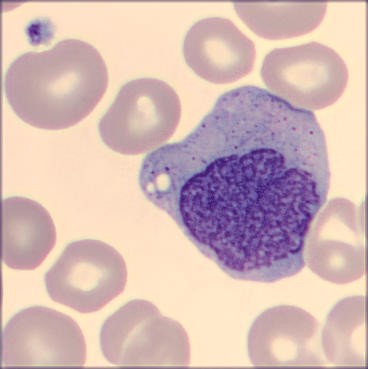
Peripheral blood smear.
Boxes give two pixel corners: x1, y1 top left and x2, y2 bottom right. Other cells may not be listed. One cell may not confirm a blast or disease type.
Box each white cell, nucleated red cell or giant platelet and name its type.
Monocyte: x1=139 y1=84 x2=329 y2=286